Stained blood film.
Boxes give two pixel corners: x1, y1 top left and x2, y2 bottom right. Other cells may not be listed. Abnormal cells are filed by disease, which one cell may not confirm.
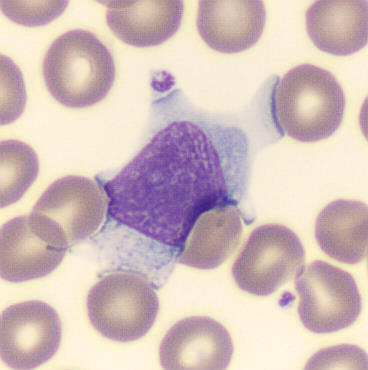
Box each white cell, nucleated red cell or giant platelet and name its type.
Hyperbasophilic/activated lymphocyte: x1=92 y1=98 x2=253 y2=287